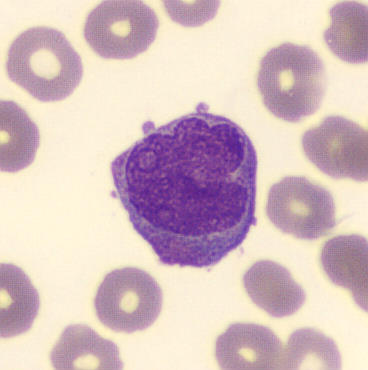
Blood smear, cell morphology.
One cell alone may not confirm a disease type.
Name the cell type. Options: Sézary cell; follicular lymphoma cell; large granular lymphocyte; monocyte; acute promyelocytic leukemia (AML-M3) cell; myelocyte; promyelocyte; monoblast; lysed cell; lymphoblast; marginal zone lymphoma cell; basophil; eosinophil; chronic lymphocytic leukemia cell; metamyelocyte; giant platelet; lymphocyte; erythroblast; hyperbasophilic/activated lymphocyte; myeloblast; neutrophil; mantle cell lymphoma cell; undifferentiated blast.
This is an acute promyelocytic leukemia (AML-M3) cell.